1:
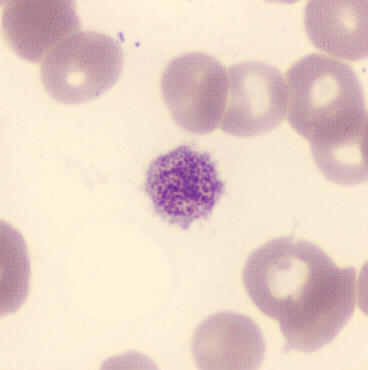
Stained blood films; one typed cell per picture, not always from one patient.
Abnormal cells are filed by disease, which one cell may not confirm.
Giant platelet.
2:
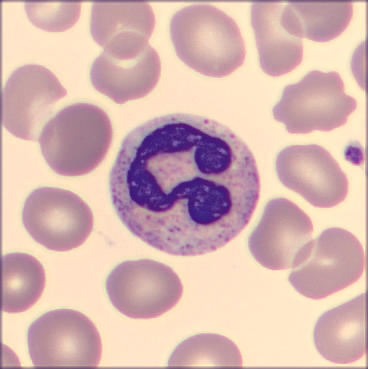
Neutrophil.
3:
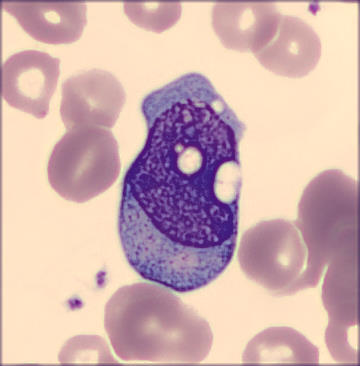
Monocyte.
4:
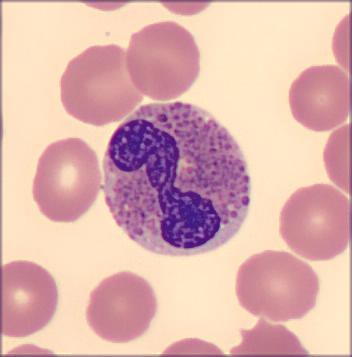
Eosinophil.
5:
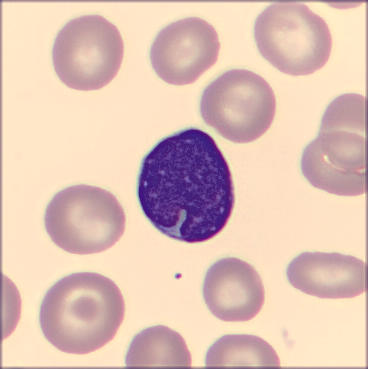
Lymphoblast.
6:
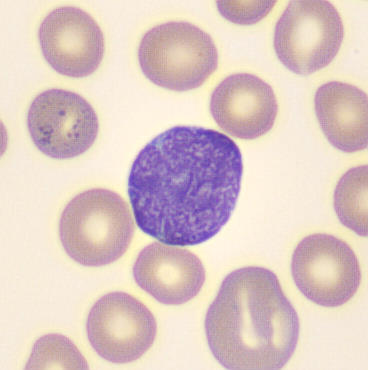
Undifferentiated blast.